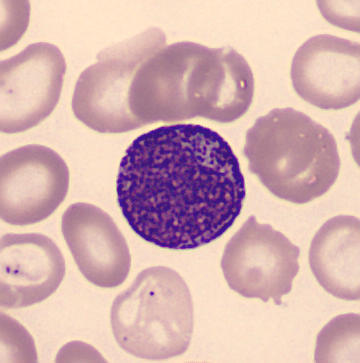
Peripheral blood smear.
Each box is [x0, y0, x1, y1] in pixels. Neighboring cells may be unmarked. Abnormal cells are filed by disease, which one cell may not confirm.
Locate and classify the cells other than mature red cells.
Myelocyte: [113, 120, 247, 253]